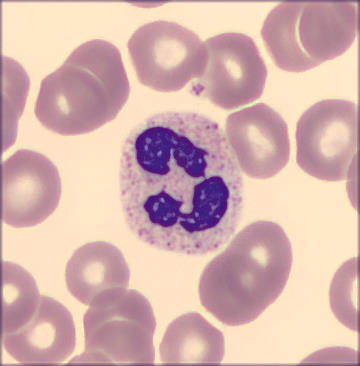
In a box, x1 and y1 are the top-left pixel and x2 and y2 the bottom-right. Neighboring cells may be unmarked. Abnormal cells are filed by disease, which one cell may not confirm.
Blood smear, cell morphology.
Neutrophil: x1=117 y1=107 x2=245 y2=256